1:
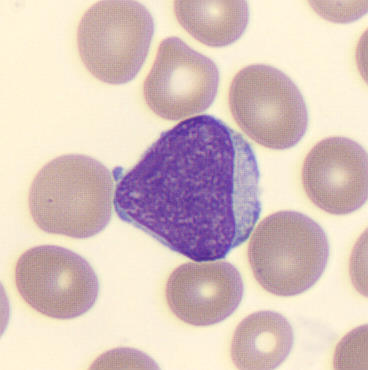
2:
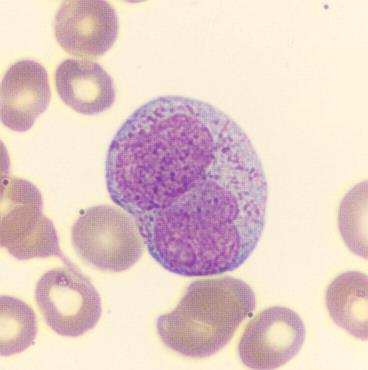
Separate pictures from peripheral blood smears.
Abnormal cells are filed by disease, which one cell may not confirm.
1: mantle cell lymphoma cell
2: acute promyelocytic leukemia (AML-M3) cell